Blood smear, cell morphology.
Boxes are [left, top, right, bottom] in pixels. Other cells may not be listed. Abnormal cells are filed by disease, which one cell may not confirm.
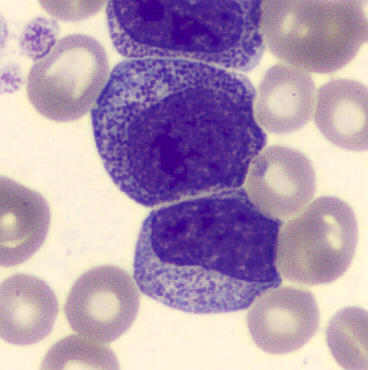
Promyelocyte: [89, 53, 267, 210]
Myelocyte: [130, 168, 336, 321]